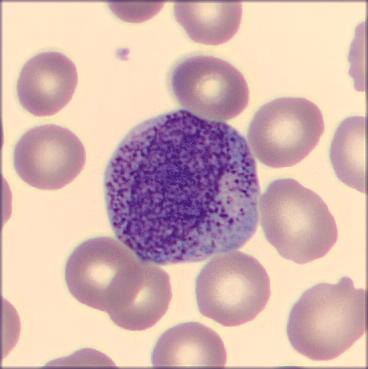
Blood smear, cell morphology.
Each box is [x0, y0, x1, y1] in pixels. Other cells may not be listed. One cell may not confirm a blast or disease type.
[99, 107, 260, 266]: promyelocyte